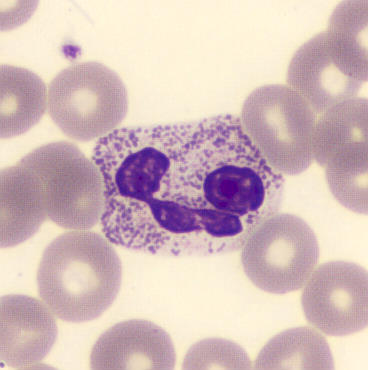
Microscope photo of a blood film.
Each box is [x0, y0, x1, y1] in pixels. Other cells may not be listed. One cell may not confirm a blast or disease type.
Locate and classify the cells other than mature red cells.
Neutrophil: [91, 111, 285, 262]